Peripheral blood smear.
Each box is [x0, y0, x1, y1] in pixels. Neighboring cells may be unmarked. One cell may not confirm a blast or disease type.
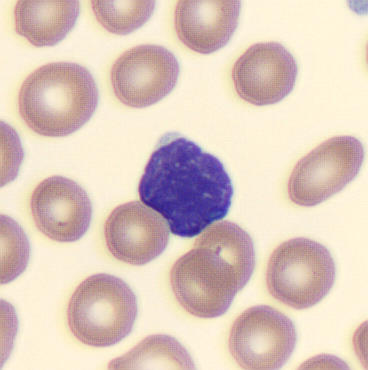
Lymphoblast: [136, 127, 236, 238]